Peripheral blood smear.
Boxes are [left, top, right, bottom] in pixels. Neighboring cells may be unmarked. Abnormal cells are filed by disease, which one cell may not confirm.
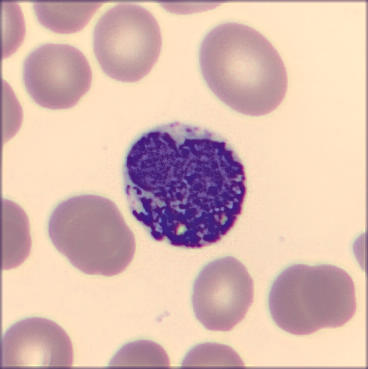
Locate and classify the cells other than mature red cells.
Basophil: [121, 119, 249, 249]